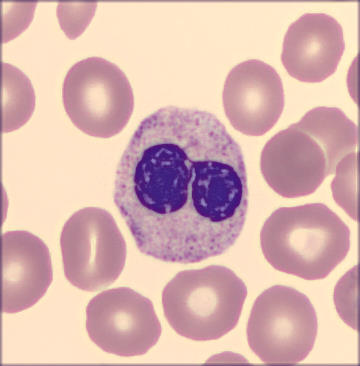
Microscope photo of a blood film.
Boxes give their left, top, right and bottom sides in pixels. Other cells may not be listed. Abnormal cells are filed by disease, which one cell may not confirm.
left=112, top=105, right=252, bottom=265: neutrophil